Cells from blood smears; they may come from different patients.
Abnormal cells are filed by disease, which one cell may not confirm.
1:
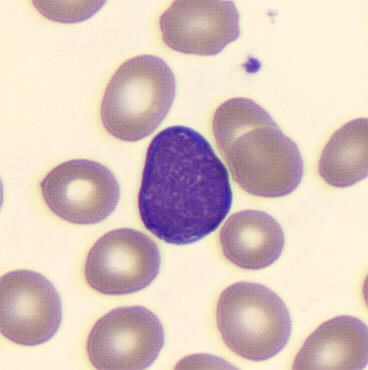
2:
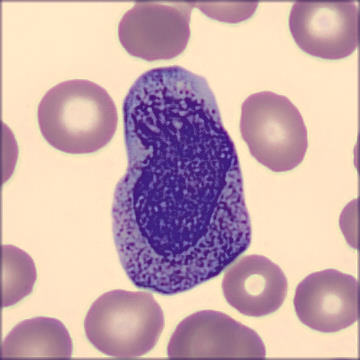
1: lymphoblast
2: acute promyelocytic leukemia (AML-M3) cell